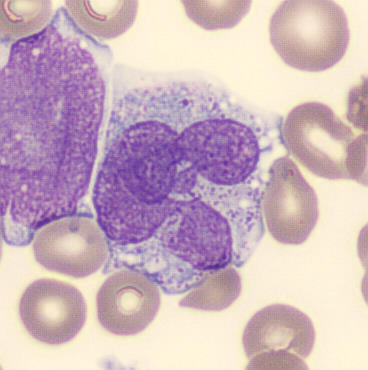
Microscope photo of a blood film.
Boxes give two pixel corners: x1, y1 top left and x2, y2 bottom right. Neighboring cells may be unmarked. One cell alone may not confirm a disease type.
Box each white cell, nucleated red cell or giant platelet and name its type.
Lymphoblast: x1=0 y1=24 x2=93 y2=215
Monocyte: x1=92 y1=58 x2=272 y2=302